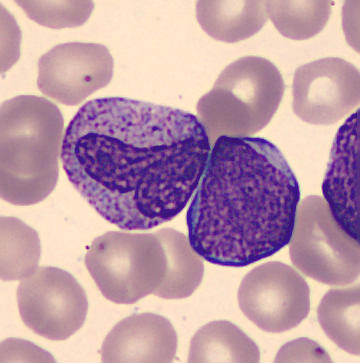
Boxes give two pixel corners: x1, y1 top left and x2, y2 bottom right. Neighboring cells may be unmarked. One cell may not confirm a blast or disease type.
Microscope photo of a blood film.
x1=58 y1=93 x2=210 y2=232: metamyelocyte
x1=180 y1=144 x2=298 y2=257: undifferentiated blast